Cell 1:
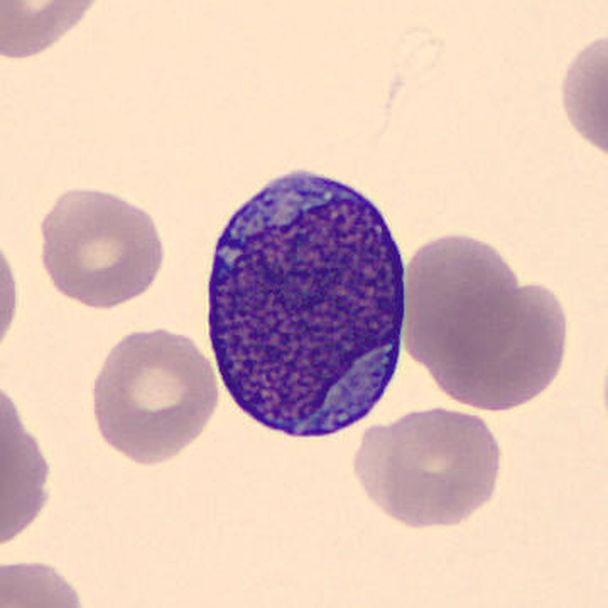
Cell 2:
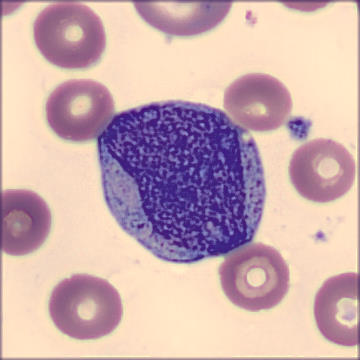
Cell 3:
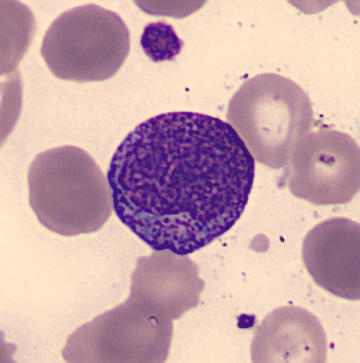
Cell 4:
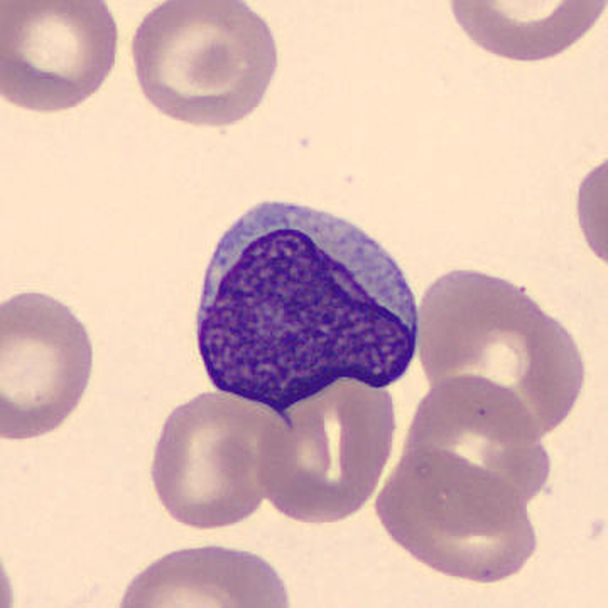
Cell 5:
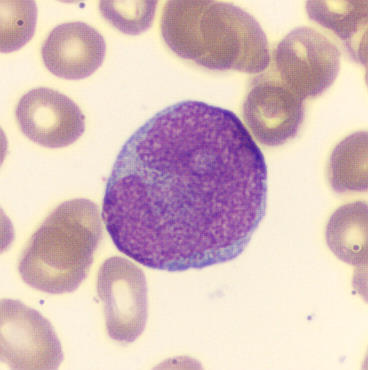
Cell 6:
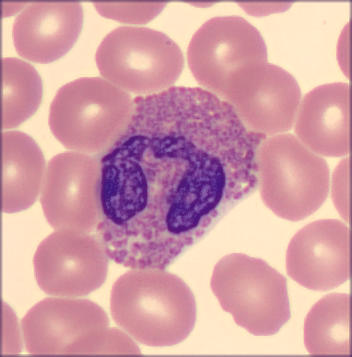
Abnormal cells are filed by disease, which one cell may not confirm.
Stained blood films; one typed cell per picture, not always from one patient.
Cell 1: myeloblast
Cell 2: acute promyelocytic leukemia (AML-M3) cell
Cell 3: promyelocyte
Cell 4: myeloblast
Cell 5: acute promyelocytic leukemia (AML-M3) cell
Cell 6: eosinophil